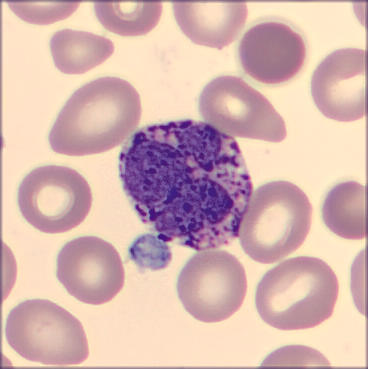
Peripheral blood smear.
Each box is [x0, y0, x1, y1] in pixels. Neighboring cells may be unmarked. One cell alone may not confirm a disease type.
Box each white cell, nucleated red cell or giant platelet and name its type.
Basophil: [116, 116, 254, 251]